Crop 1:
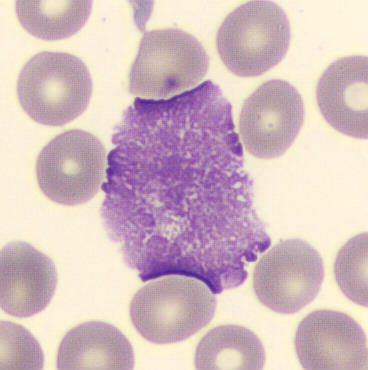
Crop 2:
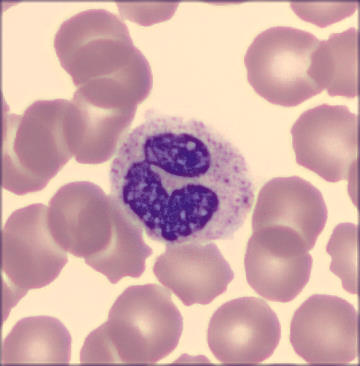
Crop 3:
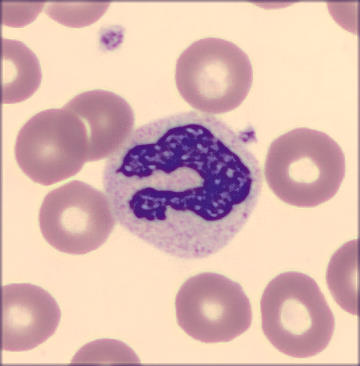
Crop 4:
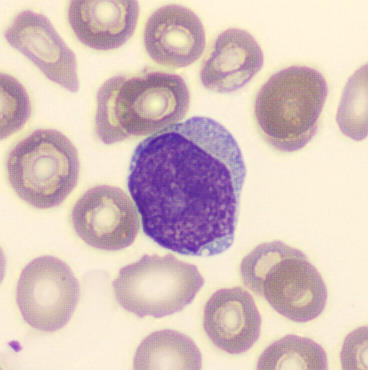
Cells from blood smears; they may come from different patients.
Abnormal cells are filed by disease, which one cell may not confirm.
Crop 1: lysed cell
Crop 2: neutrophil
Crop 3: neutrophil
Crop 4: undifferentiated blast